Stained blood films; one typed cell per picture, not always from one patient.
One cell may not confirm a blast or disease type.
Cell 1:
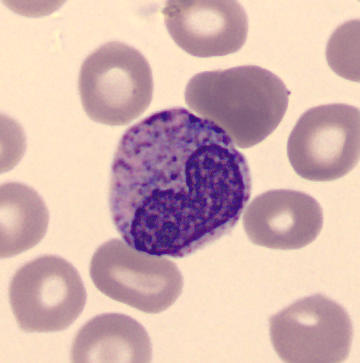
Metamyelocyte.
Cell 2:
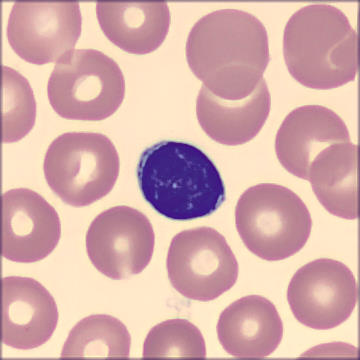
Chronic lymphocytic leukemia cell.
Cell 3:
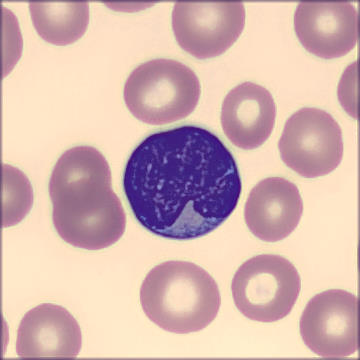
Undifferentiated blast.
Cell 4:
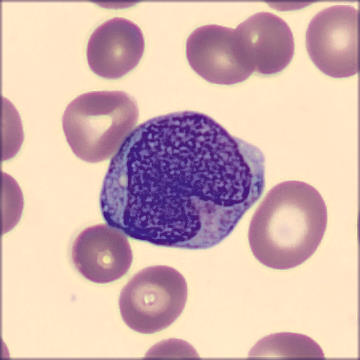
Acute promyelocytic leukemia (AML-M3) cell.